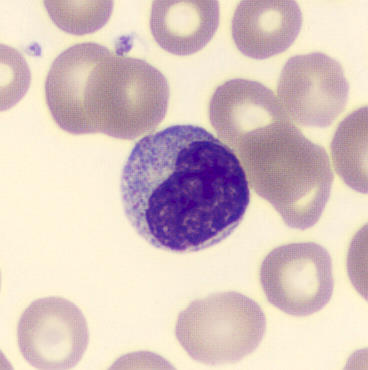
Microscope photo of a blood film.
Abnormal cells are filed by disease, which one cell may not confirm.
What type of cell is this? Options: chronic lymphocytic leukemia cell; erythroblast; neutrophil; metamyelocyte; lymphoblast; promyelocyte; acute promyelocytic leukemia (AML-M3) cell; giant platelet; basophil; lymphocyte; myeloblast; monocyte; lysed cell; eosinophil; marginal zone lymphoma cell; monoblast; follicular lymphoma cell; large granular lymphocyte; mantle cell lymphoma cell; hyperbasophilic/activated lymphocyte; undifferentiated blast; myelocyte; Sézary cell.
Myelocyte.